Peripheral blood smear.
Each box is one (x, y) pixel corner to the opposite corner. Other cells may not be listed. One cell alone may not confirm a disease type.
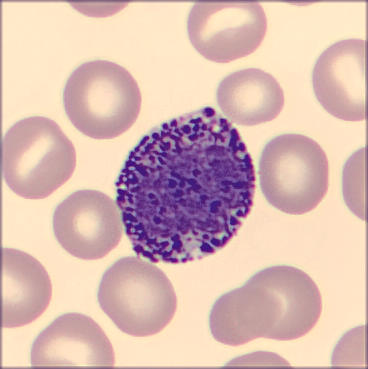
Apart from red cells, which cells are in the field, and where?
Basophil: (112, 107) to (257, 266)